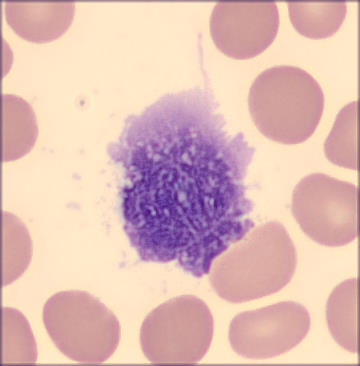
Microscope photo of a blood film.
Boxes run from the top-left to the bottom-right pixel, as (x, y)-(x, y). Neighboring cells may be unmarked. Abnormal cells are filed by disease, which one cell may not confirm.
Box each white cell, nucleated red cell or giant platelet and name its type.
Lysed cell: (107, 89)-(254, 277)